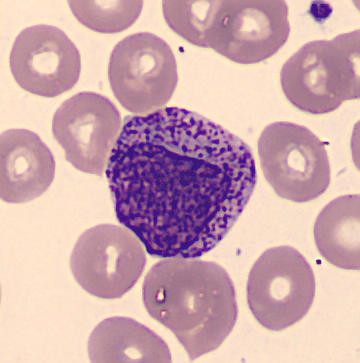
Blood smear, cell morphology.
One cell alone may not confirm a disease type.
This is a myelocyte.